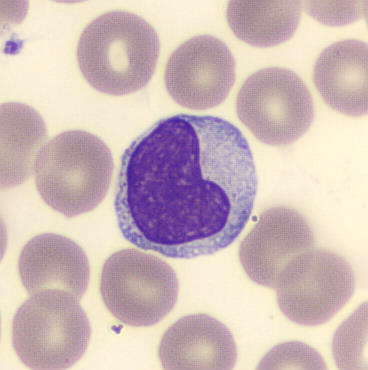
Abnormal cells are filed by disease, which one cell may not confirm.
Microscope photo of a blood film.
Classified as a hyperbasophilic/activated lymphocyte.